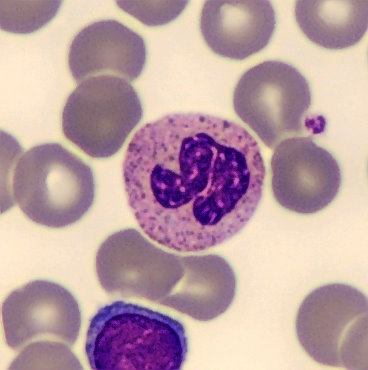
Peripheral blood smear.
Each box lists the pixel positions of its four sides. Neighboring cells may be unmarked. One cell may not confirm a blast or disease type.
left=82, top=300, right=190, bottom=369: lymphocyte
left=120, top=107, right=266, bottom=254: neutrophil